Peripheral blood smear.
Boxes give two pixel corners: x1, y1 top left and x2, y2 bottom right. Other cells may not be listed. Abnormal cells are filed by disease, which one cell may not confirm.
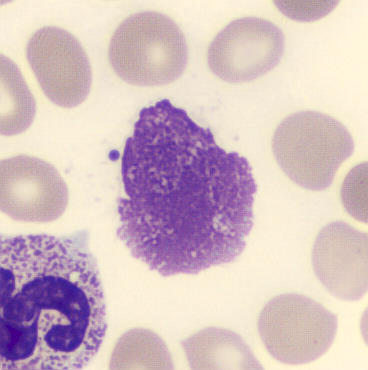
Lysed cell: x1=113 y1=98 x2=259 y2=278